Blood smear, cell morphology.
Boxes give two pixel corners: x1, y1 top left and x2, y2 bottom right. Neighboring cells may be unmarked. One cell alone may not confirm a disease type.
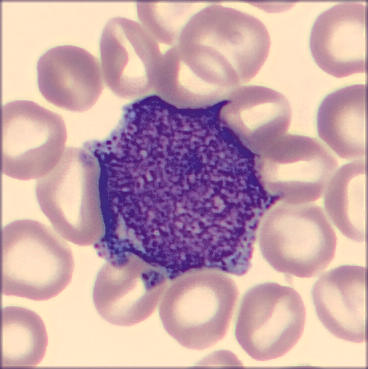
Myeloblast: x1=83 y1=92 x2=266 y2=286